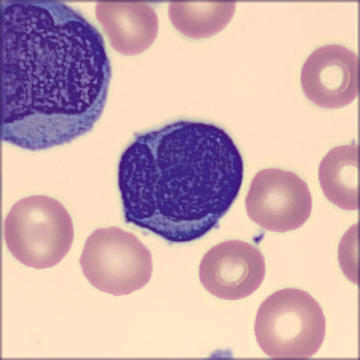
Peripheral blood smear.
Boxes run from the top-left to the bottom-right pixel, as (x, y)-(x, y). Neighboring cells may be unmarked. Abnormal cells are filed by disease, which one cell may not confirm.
Acute promyelocytic leukemia (AML-M3) cell: (0, 4)-(122, 163)
Acute promyelocytic leukemia (AML-M3) cell: (116, 114)-(244, 244)